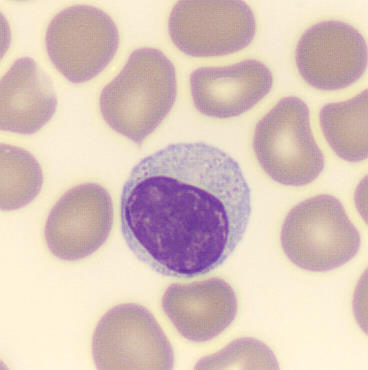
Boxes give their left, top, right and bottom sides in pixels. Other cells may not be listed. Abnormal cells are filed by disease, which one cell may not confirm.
Blood smear, cell morphology.
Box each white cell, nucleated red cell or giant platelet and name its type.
Large granular lymphocyte: left=116, top=139, right=255, bottom=281